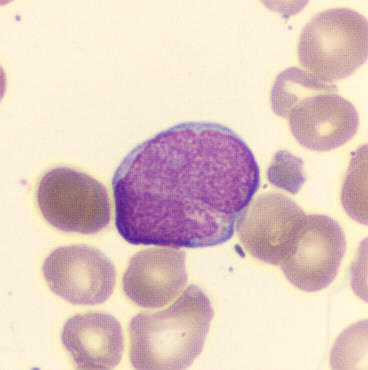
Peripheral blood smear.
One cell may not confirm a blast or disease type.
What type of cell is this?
Acute promyelocytic leukemia (AML-M3) cell.